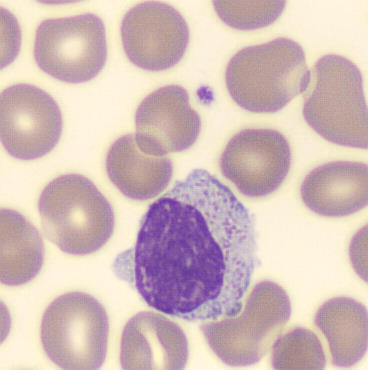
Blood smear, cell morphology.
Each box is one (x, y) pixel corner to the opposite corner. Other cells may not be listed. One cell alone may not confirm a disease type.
(127, 167) to (260, 322): large granular lymphocyte